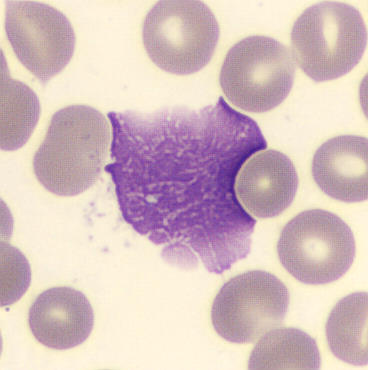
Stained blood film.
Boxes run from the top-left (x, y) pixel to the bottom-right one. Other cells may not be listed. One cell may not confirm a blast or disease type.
Lysed cell: (106, 100) to (270, 276)